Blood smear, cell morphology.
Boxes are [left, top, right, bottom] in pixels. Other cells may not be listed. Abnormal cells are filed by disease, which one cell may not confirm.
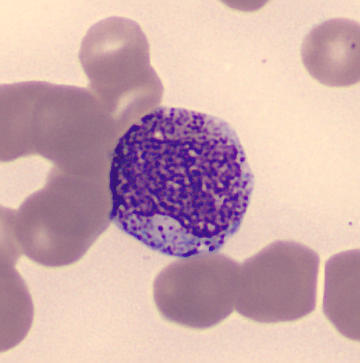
[107, 103, 255, 256]: myelocyte